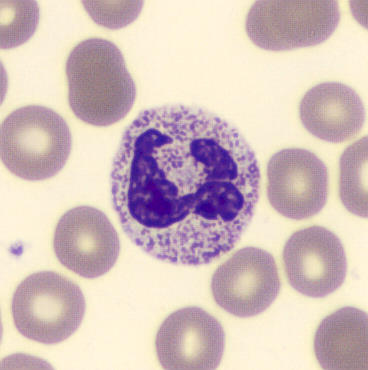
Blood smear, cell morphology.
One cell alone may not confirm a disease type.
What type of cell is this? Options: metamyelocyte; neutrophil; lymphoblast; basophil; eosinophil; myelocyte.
Neutrophil.